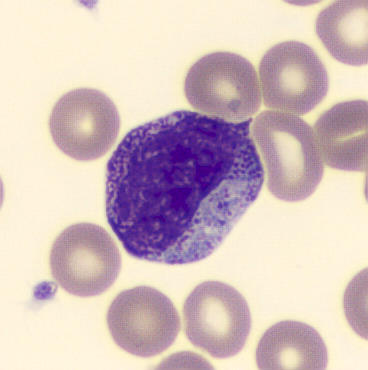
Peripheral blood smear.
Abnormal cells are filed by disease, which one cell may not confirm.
This is a promyelocyte.